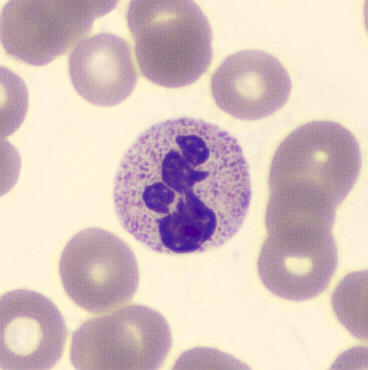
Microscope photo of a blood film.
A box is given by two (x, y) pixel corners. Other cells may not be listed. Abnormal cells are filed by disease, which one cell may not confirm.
Neutrophil: (110, 115)-(253, 258)